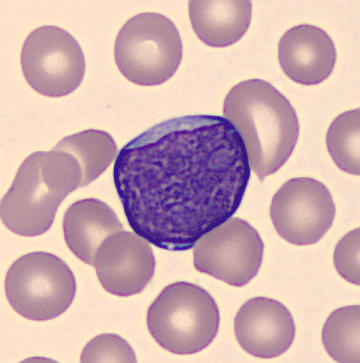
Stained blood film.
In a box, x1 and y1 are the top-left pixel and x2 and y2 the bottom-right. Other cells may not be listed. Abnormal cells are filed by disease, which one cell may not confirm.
Lymphoblast: x1=112 y1=113 x2=252 y2=253